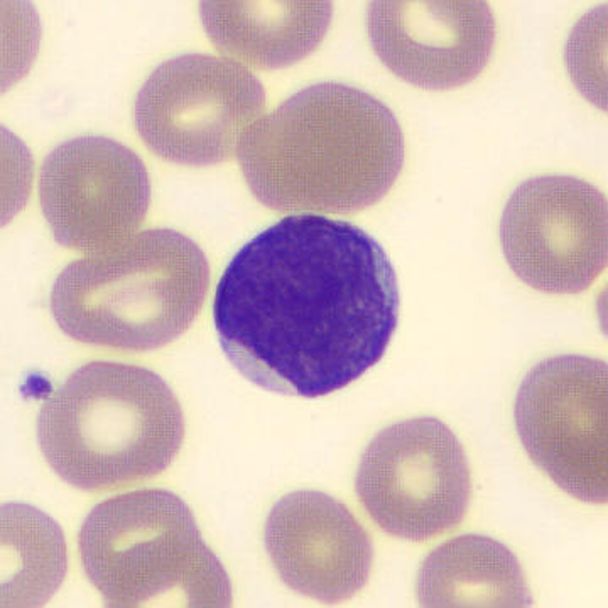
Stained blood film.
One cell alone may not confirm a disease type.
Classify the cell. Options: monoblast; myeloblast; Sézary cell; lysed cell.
Myeloblast.